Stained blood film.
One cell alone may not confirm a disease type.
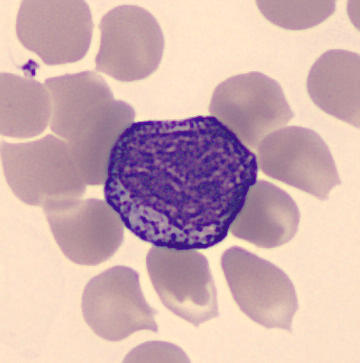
This is a promyelocyte.